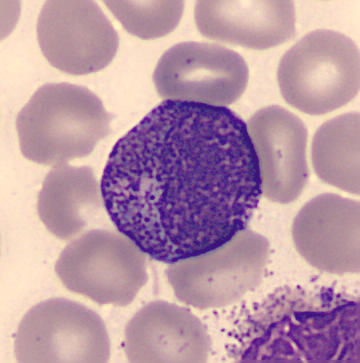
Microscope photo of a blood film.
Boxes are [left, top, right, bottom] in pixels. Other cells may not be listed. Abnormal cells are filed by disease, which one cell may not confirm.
Promyelocyte: [99, 98, 264, 264]